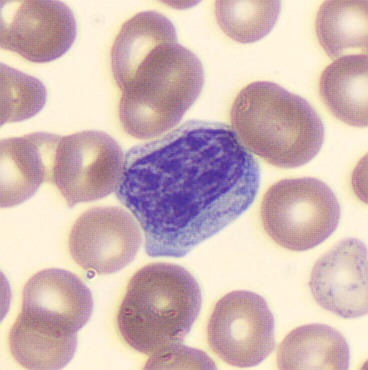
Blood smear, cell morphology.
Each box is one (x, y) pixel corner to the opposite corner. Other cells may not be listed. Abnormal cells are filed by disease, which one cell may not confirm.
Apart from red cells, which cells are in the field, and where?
Myelocyte: (115, 117) to (263, 261)